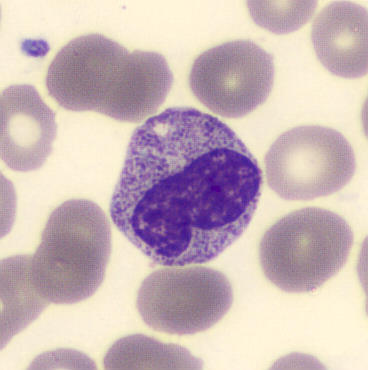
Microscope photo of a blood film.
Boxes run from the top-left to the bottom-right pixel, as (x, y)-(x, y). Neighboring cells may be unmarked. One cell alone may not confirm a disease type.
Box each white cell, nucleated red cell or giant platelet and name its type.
Metamyelocyte: (108, 106)-(264, 269)